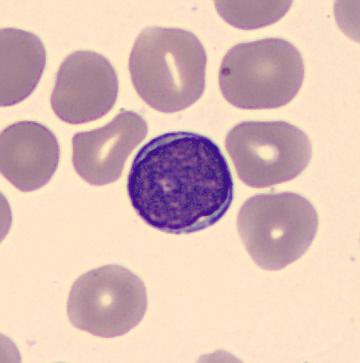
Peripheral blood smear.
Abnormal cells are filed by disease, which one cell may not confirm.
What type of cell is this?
This is a chronic lymphocytic leukemia cell.